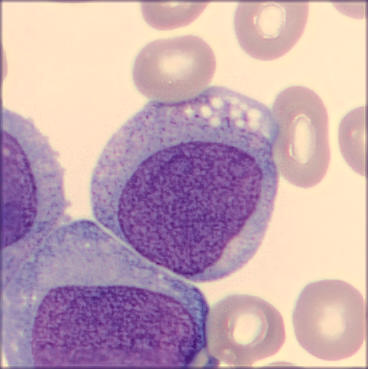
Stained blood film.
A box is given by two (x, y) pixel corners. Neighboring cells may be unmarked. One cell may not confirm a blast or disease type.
Monoblast: (4, 238)-(200, 356)
Monoblast: (88, 84)-(276, 288)